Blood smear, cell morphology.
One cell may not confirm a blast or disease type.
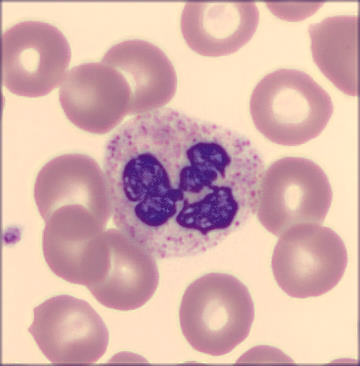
This is a neutrophil.